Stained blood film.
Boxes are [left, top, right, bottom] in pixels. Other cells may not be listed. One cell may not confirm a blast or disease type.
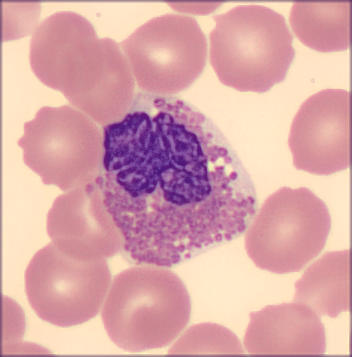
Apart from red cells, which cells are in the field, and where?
Eosinophil: [96, 93, 255, 268]